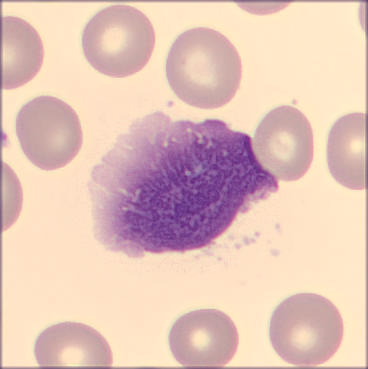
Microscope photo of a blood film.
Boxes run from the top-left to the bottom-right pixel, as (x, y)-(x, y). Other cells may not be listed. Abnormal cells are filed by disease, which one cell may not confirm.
(86, 113)-(273, 258): lysed cell